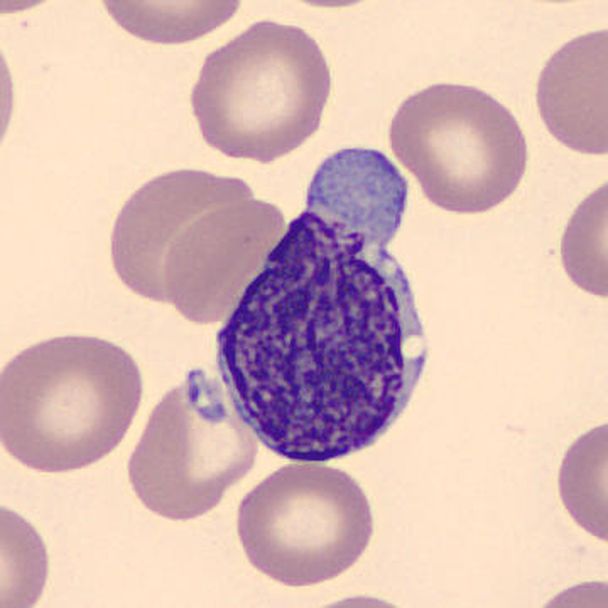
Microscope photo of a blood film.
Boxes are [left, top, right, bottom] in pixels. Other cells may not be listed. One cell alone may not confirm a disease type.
Monoblast: [201, 144, 414, 428]